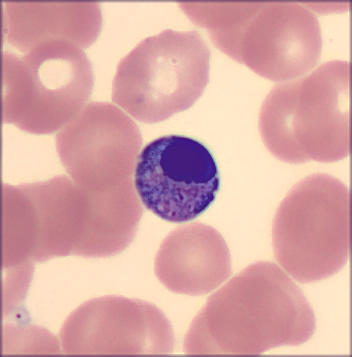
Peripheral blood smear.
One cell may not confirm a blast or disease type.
Erythroblast.